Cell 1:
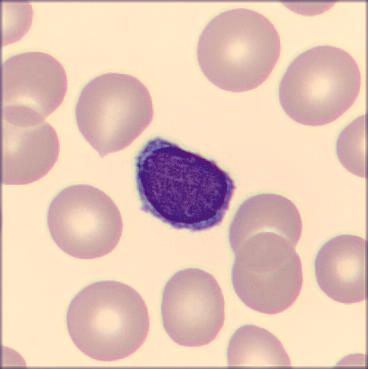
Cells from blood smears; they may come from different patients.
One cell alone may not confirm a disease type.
Lymphocyte.
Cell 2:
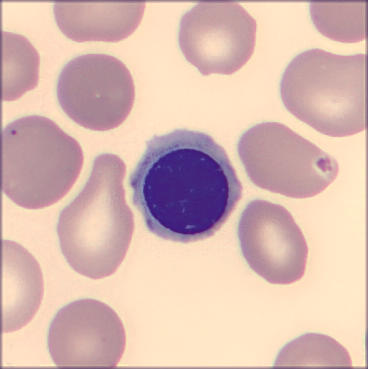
Erythroblast.
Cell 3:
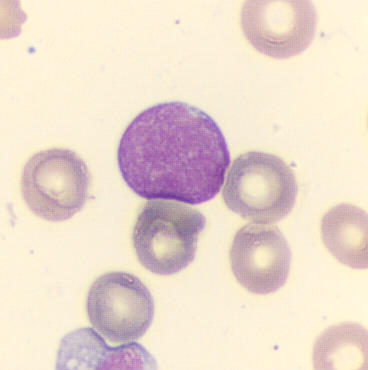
Lymphoblast.